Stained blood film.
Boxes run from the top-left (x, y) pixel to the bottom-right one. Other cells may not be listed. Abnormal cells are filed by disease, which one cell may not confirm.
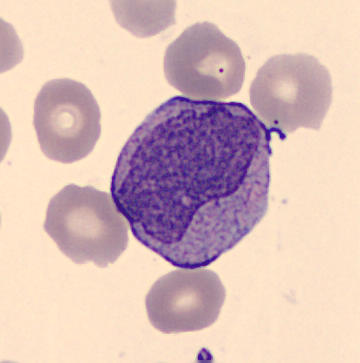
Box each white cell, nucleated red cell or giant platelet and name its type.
Acute promyelocytic leukemia (AML-M3) cell: (109, 94) to (271, 269)